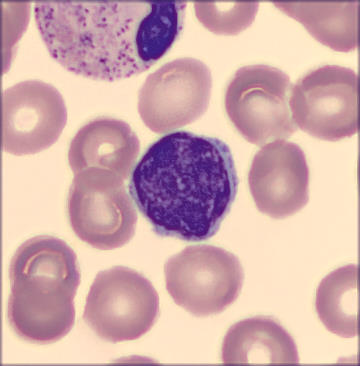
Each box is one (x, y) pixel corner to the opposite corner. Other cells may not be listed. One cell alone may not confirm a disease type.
Peripheral blood smear.
(128, 129) to (239, 242): chronic lymphocytic leukemia cell